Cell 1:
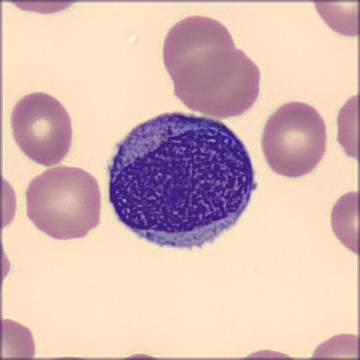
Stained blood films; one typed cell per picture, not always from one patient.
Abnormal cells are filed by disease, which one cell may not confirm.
Acute promyelocytic leukemia (AML-M3) cell.
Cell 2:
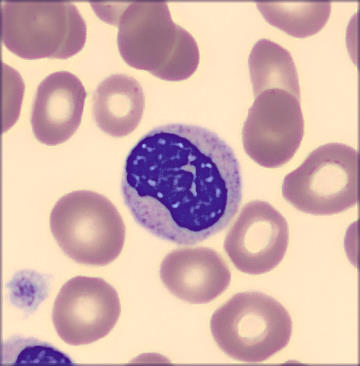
Neutrophil.